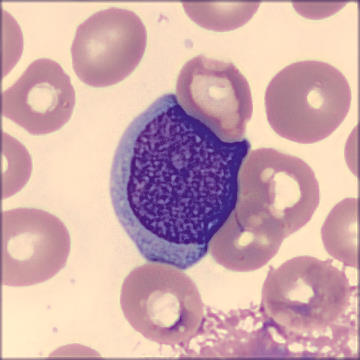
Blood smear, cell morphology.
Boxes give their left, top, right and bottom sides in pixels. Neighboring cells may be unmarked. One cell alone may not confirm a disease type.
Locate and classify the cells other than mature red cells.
Undifferentiated blast: left=106, top=93, right=248, bottom=270